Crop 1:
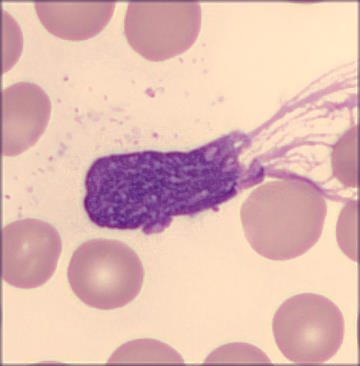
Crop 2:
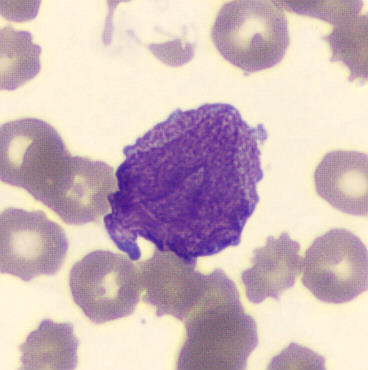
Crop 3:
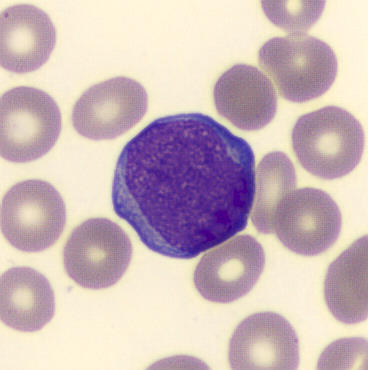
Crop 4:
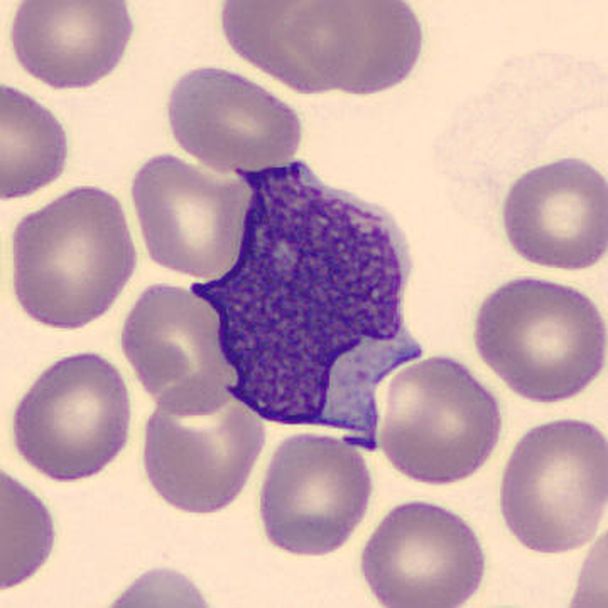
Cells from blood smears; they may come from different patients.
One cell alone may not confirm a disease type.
Crop 1: lysed cell
Crop 2: acute promyelocytic leukemia (AML-M3) cell
Crop 3: undifferentiated blast
Crop 4: lymphoblast